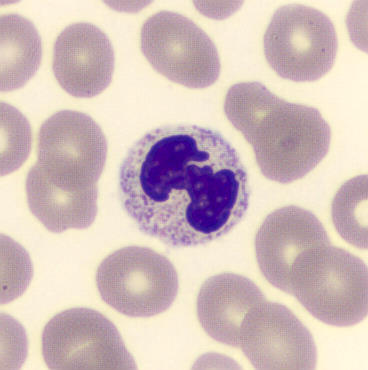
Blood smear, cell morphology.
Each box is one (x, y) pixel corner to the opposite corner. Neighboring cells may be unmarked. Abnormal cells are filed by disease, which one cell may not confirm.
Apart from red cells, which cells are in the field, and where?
Neutrophil: (118, 119) to (250, 251)